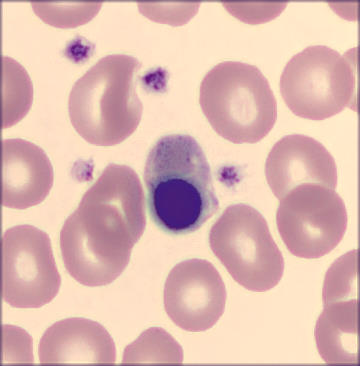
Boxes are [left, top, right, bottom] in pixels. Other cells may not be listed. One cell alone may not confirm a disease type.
Peripheral blood smear.
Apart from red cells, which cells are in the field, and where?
Erythroblast: [143, 133, 216, 234]